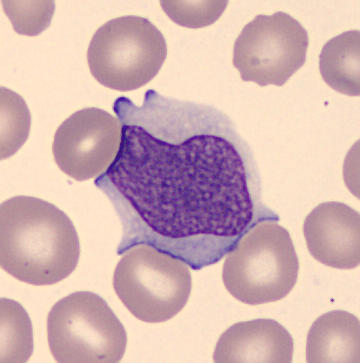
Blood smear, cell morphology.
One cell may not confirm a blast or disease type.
Cell type: monocyte.